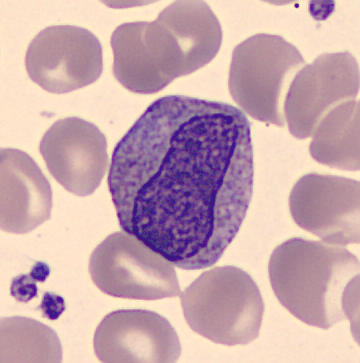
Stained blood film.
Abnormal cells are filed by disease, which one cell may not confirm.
Myelocyte.